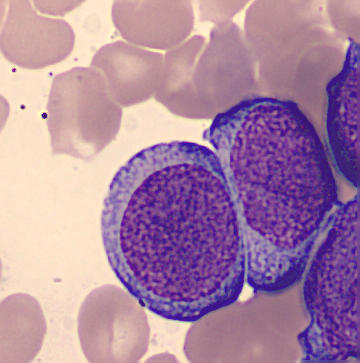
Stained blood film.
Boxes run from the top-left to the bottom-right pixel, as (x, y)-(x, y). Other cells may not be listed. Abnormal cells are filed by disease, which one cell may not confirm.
(96, 139)-(247, 324): monoblast
(205, 81)-(348, 304): monoblast